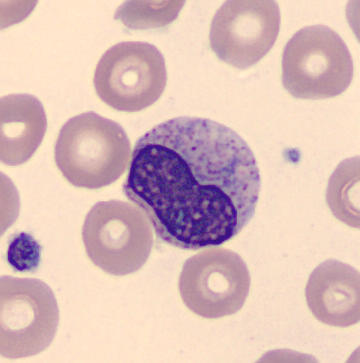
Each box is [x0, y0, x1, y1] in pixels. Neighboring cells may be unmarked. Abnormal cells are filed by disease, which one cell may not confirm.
Blood smear, cell morphology.
Metamyelocyte: [121, 113, 262, 253]